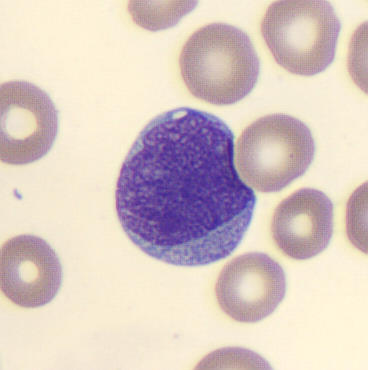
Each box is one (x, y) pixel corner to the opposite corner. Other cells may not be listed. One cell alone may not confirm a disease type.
Microscope photo of a blood film.
(112, 105) to (259, 269): myeloblast